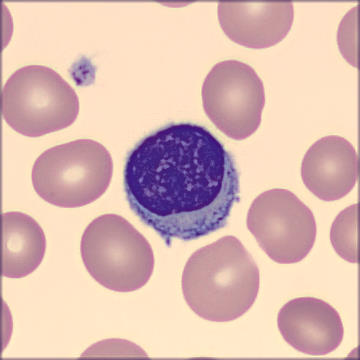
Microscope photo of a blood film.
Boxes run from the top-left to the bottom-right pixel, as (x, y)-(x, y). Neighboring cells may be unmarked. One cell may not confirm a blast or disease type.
Large granular lymphocyte: (122, 120)-(241, 243)